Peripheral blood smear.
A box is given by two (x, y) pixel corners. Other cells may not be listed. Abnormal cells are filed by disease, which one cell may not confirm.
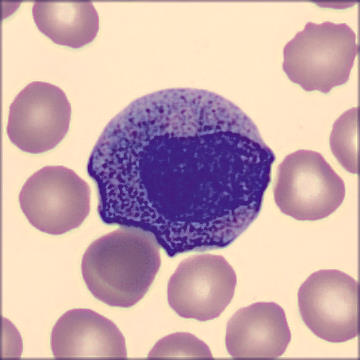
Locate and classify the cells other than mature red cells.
Acute promyelocytic leukemia (AML-M3) cell: (84, 84)-(276, 259)